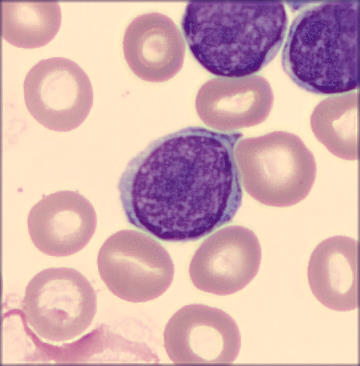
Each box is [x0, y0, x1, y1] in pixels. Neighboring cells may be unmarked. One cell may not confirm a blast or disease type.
Peripheral blood smear.
Chronic lymphocytic leukemia cell: [117, 125, 243, 244]
Chronic lymphocytic leukemia cell: [179, 1, 292, 77]
Chronic lymphocytic leukemia cell: [281, 0, 358, 95]
3 cells are marked: chronic lymphocytic leukemia cell (3).